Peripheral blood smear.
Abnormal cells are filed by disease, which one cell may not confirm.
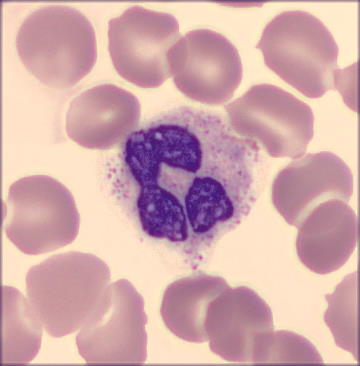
Cell type: neutrophil.